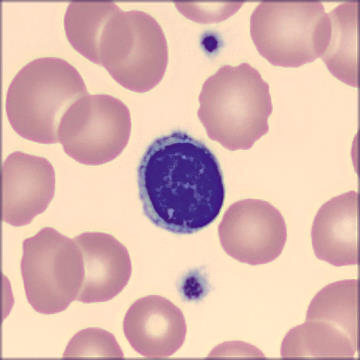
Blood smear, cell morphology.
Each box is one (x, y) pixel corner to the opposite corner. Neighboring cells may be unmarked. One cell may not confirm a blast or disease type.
Chronic lymphocytic leukemia cell: (136, 129) to (226, 235)